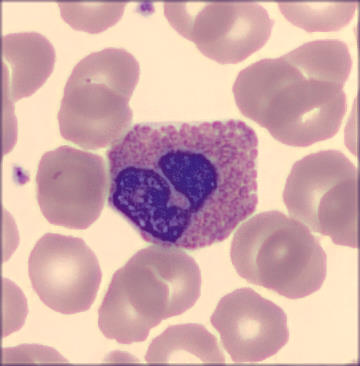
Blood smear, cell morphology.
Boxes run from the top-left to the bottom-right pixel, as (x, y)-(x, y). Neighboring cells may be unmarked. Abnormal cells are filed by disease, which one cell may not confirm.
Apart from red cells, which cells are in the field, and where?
Eosinophil: (106, 117)-(259, 252)